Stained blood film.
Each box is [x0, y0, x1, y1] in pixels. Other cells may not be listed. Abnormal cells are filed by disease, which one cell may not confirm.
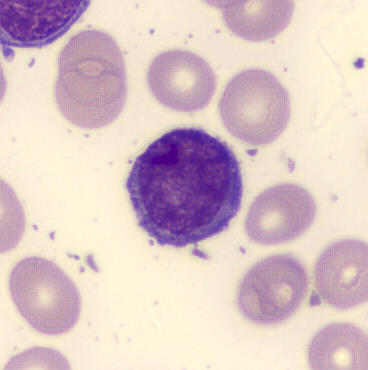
[124, 124, 244, 249]: lymphoblast